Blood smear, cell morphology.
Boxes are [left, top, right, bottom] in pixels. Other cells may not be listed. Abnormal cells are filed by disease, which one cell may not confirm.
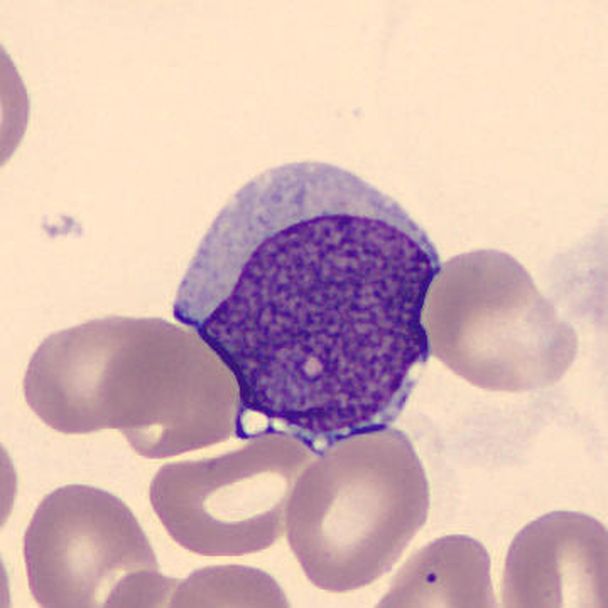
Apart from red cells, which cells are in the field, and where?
Myeloblast: [174, 162, 443, 447]